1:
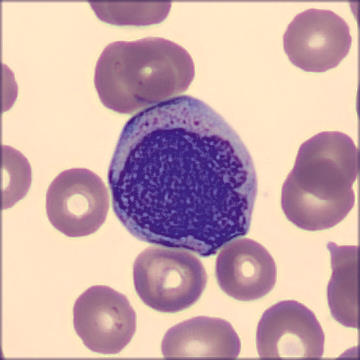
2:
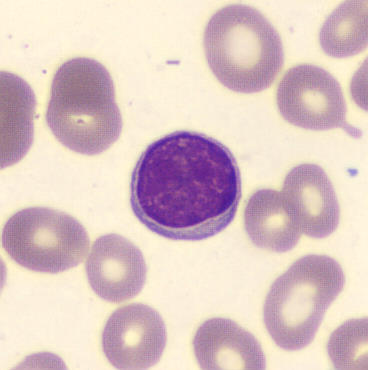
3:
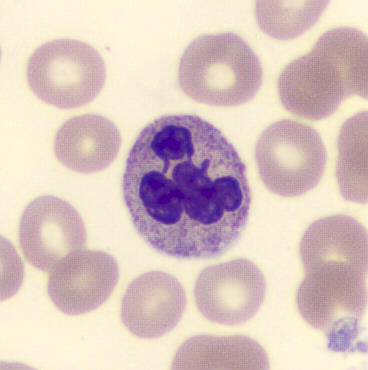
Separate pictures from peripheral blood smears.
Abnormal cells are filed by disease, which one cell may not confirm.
1: acute promyelocytic leukemia (AML-M3) cell
2: lymphocyte
3: neutrophil